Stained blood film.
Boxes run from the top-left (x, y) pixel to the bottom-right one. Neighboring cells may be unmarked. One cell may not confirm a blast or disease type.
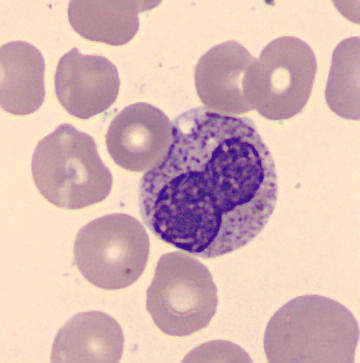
Metamyelocyte: (136, 106) to (279, 260)